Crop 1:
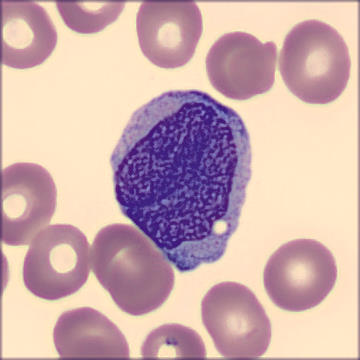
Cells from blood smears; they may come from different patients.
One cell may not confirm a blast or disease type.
Acute promyelocytic leukemia (AML-M3) cell.
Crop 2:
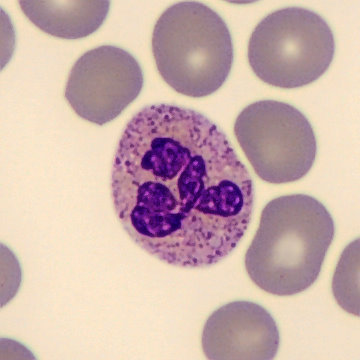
Neutrophil.
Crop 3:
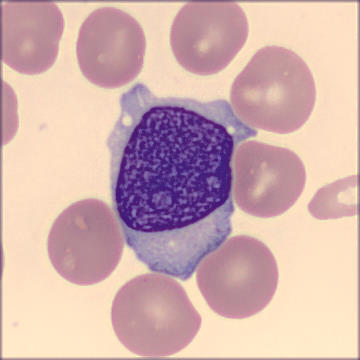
Undifferentiated blast.